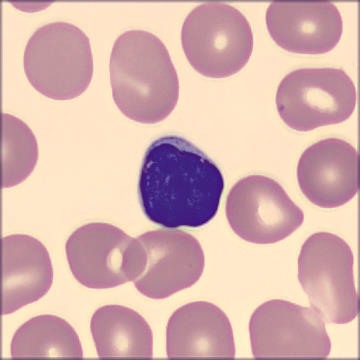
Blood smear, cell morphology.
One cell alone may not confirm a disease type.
Chronic lymphocytic leukemia cell.